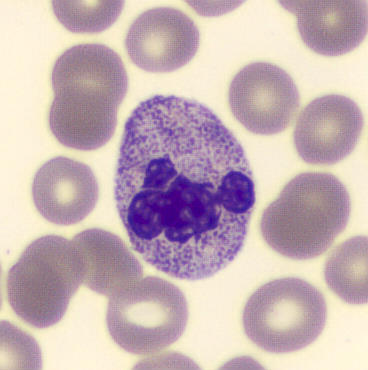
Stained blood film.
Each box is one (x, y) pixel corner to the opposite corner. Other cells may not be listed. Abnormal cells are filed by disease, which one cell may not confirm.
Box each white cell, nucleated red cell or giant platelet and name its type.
Neutrophil: (110, 91) to (259, 282)